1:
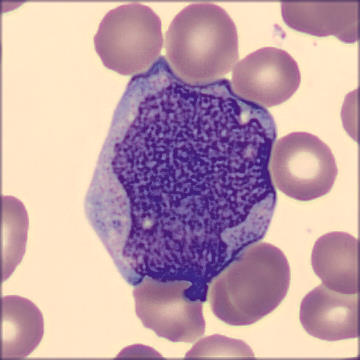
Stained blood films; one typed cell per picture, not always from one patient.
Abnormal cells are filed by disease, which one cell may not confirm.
Acute promyelocytic leukemia (AML-M3) cell.
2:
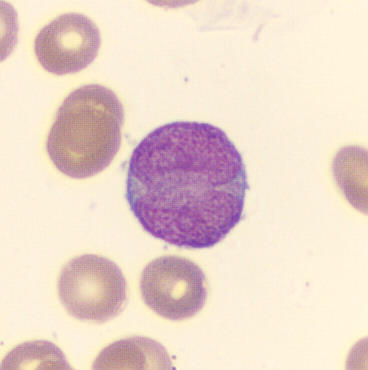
Acute promyelocytic leukemia (AML-M3) cell.
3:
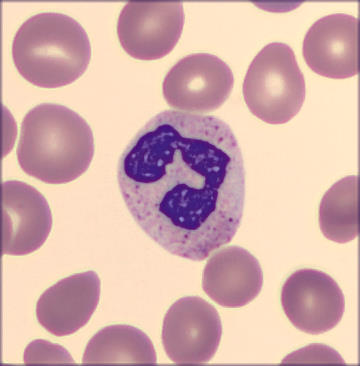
Neutrophil.
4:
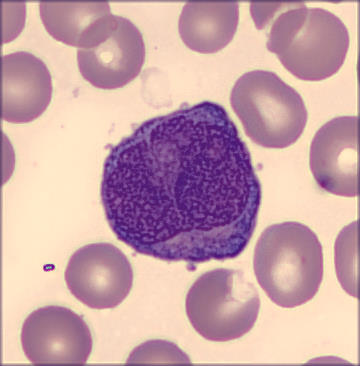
Acute promyelocytic leukemia (AML-M3) cell.